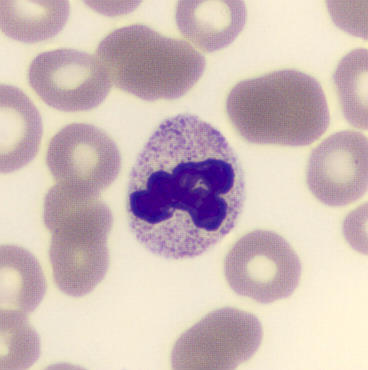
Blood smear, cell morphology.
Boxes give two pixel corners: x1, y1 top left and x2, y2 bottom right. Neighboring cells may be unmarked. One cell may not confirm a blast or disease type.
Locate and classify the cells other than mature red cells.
Neutrophil: x1=124 y1=113 x2=248 y2=262